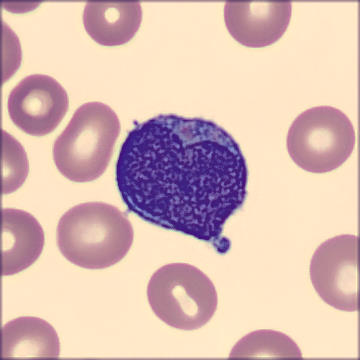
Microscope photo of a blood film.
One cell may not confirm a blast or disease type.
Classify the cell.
The cell is an acute promyelocytic leukemia (AML-M3) cell.